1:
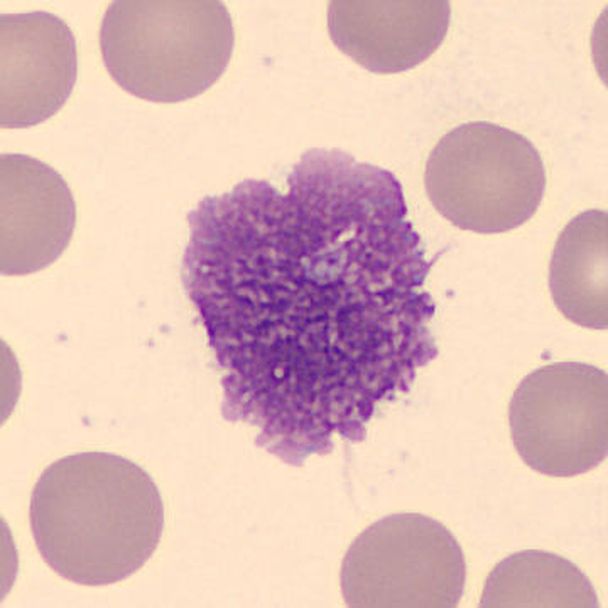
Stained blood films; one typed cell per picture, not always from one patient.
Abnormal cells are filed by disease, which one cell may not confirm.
Lysed cell.
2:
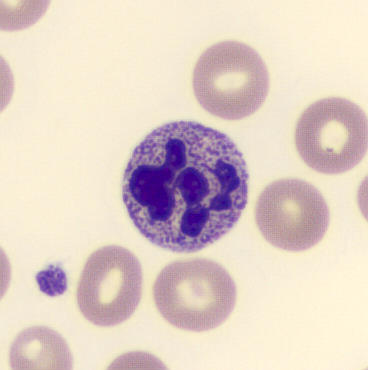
Neutrophil.
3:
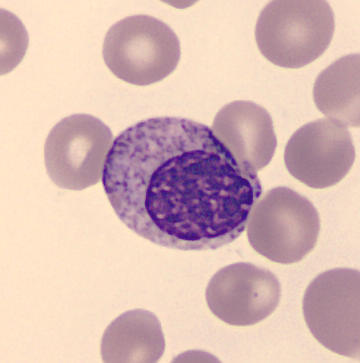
Myelocyte.